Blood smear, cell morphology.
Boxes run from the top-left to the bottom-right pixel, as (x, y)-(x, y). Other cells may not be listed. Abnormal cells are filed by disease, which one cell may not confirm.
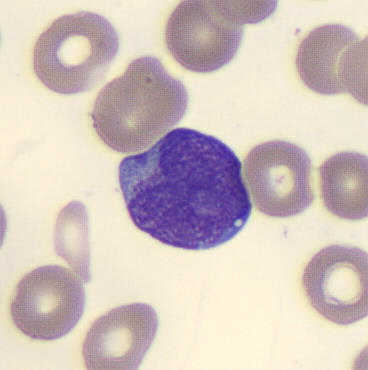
Myeloblast: (114, 123)-(255, 254)